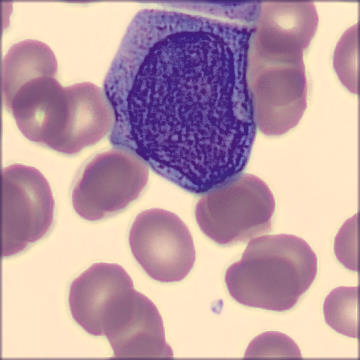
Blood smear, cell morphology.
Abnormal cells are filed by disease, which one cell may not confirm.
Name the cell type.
Acute promyelocytic leukemia (AML-M3) cell.